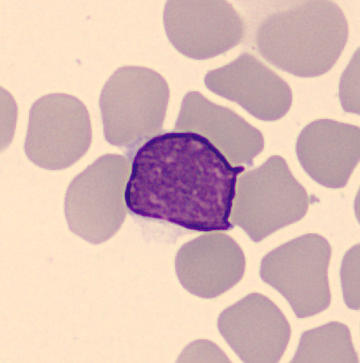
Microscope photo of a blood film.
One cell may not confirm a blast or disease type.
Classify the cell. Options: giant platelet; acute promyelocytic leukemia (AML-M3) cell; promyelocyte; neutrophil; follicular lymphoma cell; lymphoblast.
The cell is a follicular lymphoma cell.